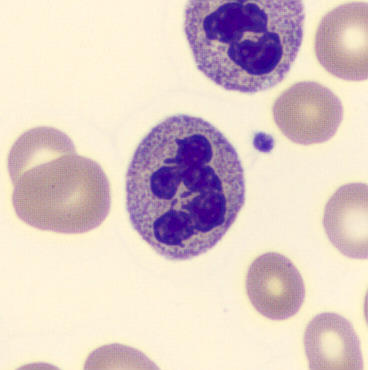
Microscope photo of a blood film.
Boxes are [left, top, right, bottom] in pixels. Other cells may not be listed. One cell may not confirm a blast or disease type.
Neutrophil: [123, 112, 249, 263]